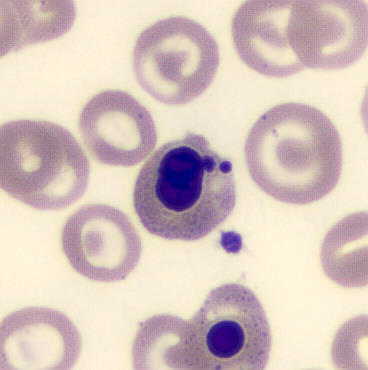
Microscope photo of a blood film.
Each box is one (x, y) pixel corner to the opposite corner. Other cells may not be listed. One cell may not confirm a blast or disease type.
(131, 131) to (237, 242): erythroblast
(181, 282) to (273, 369): erythroblast